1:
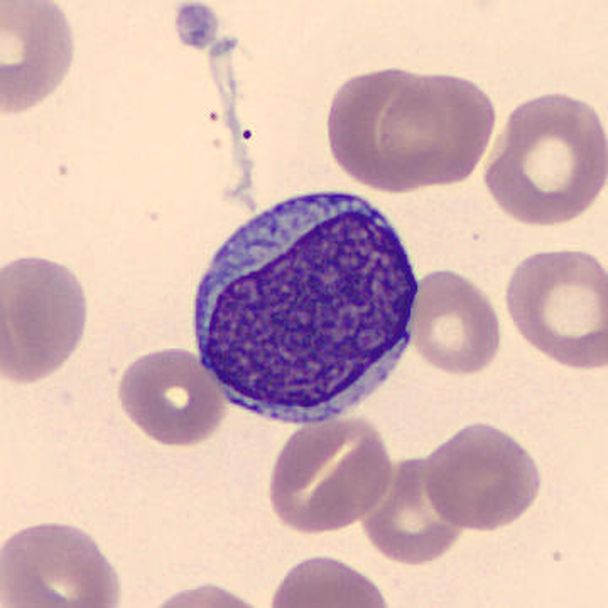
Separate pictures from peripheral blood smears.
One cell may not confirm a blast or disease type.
Monoblast.
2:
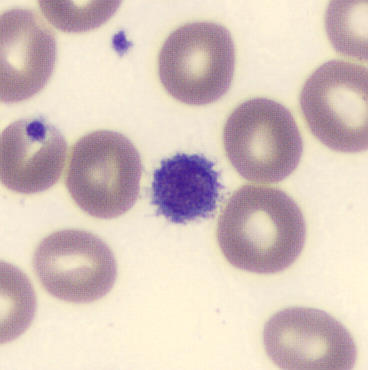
Giant platelet.
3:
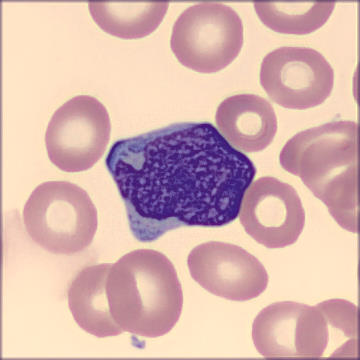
Undifferentiated blast.